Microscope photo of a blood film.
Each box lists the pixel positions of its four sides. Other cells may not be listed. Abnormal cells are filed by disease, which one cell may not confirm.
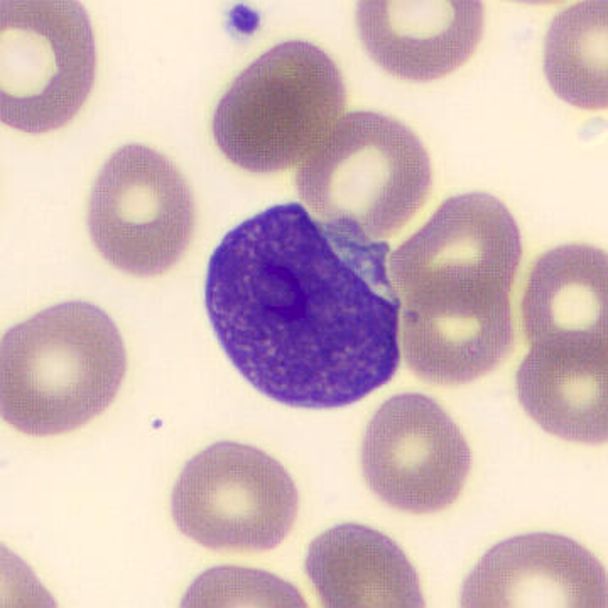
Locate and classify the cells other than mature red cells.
Myeloblast: left=199, top=200, right=406, bottom=412